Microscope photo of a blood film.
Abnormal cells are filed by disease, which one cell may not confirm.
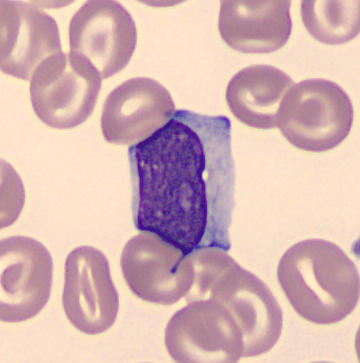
Cell type: hyperbasophilic/activated lymphocyte.